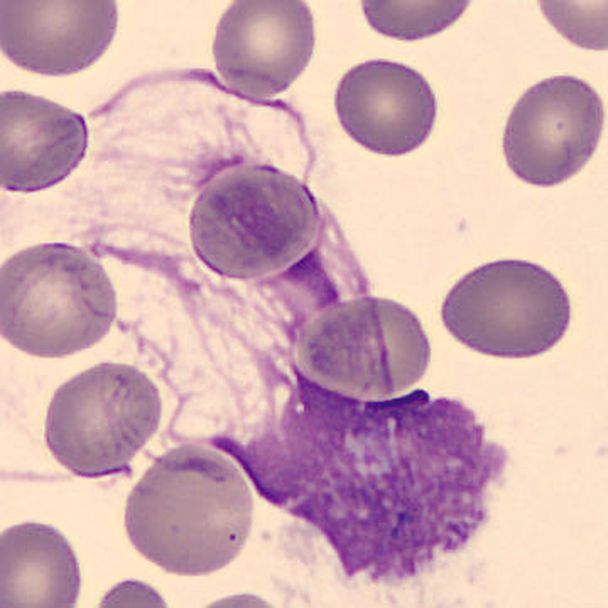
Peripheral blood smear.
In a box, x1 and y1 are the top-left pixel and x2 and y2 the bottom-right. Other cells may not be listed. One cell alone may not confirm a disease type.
Lysed cell: x1=265 y1=382 x2=493 y2=608